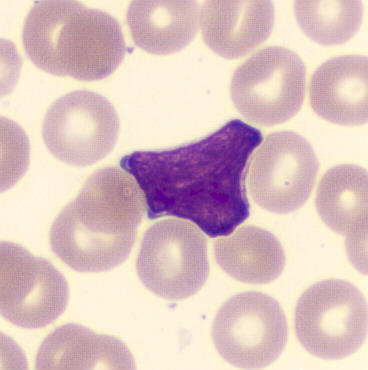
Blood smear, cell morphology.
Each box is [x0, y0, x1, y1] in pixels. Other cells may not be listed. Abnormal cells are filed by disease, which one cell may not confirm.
[121, 118, 263, 239]: follicular lymphoma cell